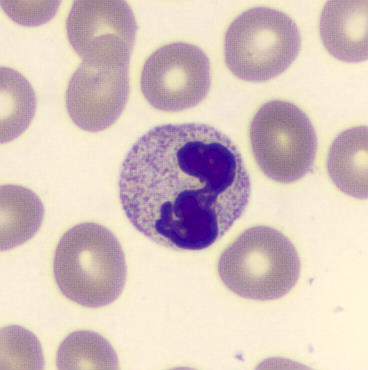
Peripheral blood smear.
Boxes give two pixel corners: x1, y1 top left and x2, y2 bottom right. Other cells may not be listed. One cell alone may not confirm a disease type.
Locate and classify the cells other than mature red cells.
Neutrophil: x1=115 y1=119 x2=253 y2=252